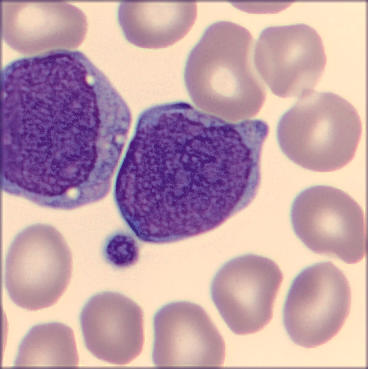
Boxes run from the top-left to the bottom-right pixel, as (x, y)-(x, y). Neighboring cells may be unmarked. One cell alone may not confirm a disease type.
Stained blood film.
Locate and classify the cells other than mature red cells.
Large granular lymphocyte: (0, 46)-(95, 196)
Myeloblast: (114, 99)-(266, 245)